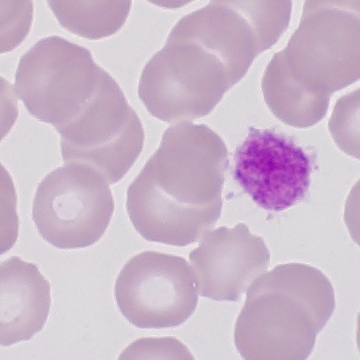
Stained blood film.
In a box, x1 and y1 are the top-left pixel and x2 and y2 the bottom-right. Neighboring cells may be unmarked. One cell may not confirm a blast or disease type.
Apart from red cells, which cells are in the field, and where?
Giant platelet: x1=230 y1=126 x2=314 y2=211